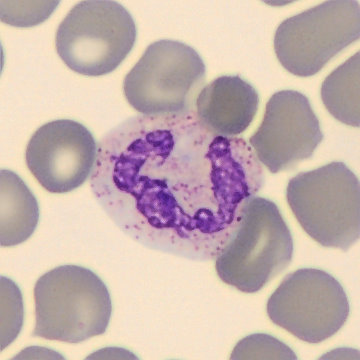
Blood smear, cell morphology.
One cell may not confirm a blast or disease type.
The cell is a neutrophil.